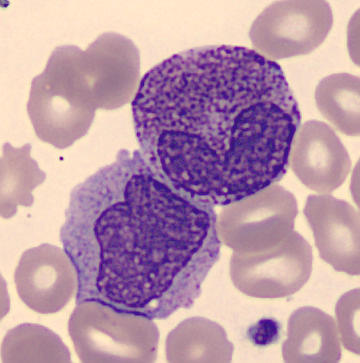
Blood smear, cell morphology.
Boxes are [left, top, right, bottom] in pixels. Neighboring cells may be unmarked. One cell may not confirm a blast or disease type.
Monocyte: [61, 168, 220, 334]
Metamyelocyte: [128, 41, 301, 205]